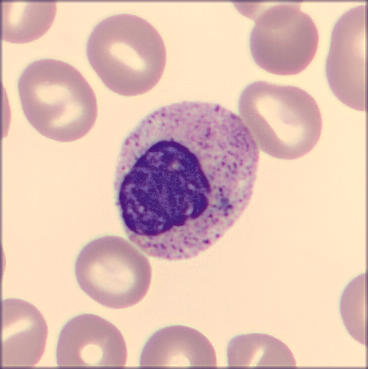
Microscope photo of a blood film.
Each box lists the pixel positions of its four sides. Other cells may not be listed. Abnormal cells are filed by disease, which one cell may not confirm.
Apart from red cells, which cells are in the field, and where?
Neutrophil: left=113, top=99, right=259, bottom=262